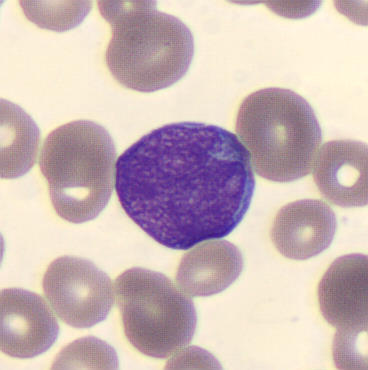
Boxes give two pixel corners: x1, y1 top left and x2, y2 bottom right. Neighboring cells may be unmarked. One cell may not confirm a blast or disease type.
Peripheral blood smear.
Myeloblast: x1=113 y1=118 x2=259 y2=251